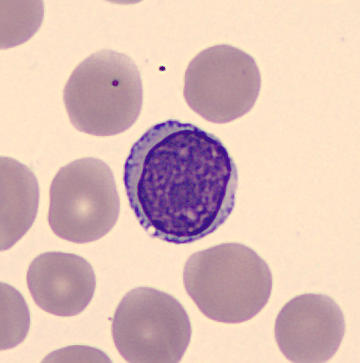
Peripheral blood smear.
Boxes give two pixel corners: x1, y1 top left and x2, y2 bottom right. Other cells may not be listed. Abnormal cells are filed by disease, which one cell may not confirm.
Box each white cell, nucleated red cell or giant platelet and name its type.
Chronic lymphocytic leukemia cell: x1=123 y1=119 x2=239 y2=245